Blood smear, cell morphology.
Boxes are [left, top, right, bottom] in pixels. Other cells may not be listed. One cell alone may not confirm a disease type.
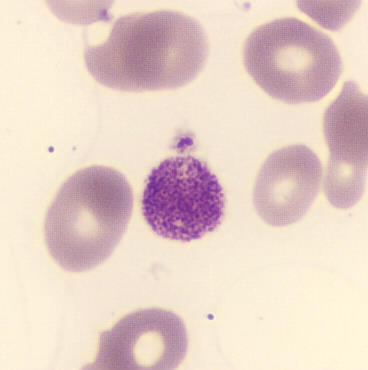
[138, 153, 228, 243]: giant platelet